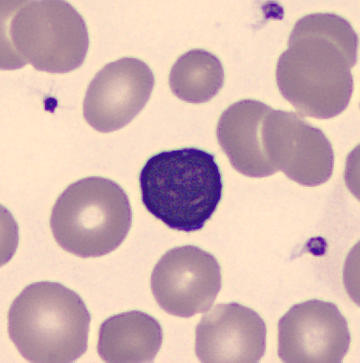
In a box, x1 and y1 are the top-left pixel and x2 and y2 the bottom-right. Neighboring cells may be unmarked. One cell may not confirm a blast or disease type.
Microscope photo of a blood film.
Lymphocyte: x1=137 y1=145 x2=223 y2=233